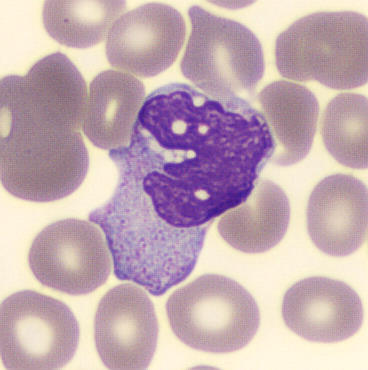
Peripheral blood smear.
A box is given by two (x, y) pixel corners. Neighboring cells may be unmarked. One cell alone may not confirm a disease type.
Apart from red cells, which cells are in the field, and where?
Monocyte: (91, 78)-(273, 284)